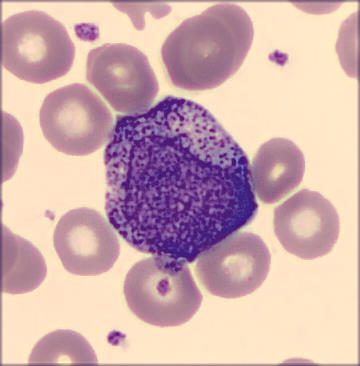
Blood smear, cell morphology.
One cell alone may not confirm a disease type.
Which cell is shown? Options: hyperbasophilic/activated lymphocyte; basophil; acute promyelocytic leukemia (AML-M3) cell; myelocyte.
The cell is a myelocyte.